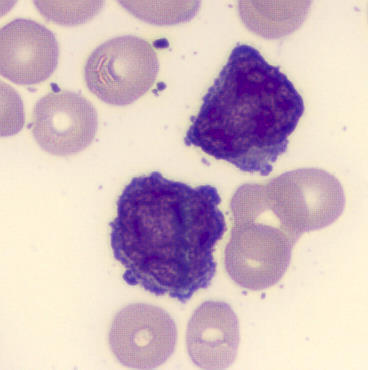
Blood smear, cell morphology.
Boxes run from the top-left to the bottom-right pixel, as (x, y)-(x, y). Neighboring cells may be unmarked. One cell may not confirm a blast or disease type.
Lymphoblast: (108, 170)-(226, 303)
Lymphoblast: (182, 42)-(306, 176)